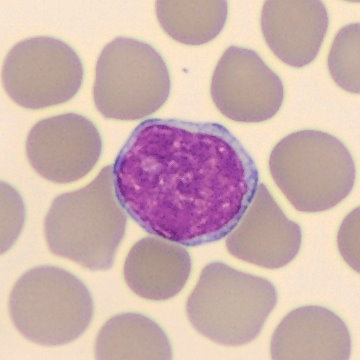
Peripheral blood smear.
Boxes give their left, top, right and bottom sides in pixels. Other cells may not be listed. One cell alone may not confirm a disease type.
left=110, top=113, right=261, bottom=249: chronic lymphocytic leukemia cell